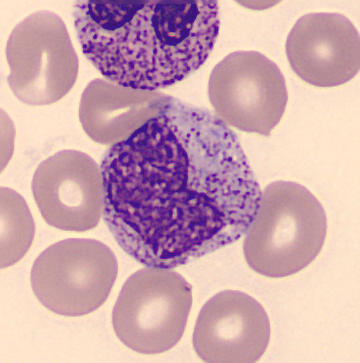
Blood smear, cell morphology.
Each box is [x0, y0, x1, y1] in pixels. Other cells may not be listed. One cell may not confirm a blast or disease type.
Metamyelocyte: [97, 96, 260, 270]